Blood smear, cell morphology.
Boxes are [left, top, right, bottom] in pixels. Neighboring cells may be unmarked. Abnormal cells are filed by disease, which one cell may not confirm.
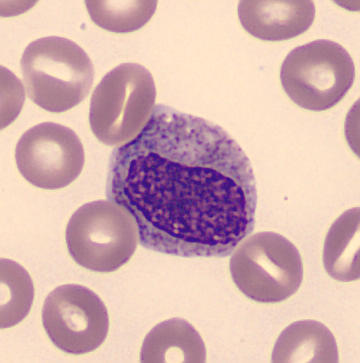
Myelocyte: [105, 103, 259, 257]